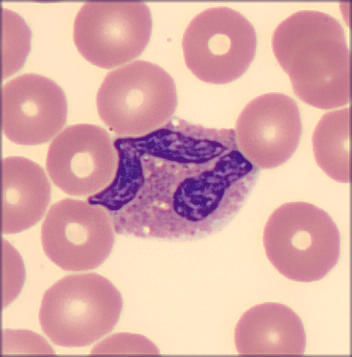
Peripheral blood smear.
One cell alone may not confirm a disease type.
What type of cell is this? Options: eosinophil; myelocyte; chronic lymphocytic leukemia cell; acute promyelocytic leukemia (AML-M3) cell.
Eosinophil.